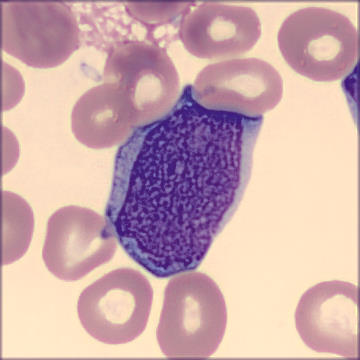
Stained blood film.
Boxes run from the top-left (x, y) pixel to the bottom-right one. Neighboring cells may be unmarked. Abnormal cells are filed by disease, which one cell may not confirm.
Undifferentiated blast: (95, 86) to (253, 278)